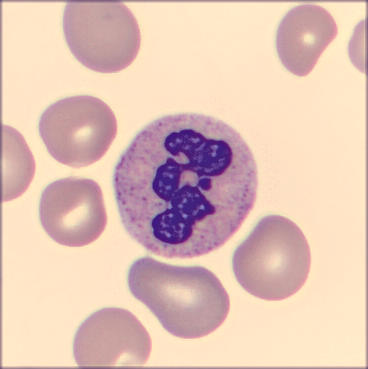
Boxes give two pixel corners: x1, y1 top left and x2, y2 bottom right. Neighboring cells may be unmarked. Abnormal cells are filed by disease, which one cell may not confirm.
Microscope photo of a blood film.
Neutrophil: x1=111 y1=111 x2=259 y2=262